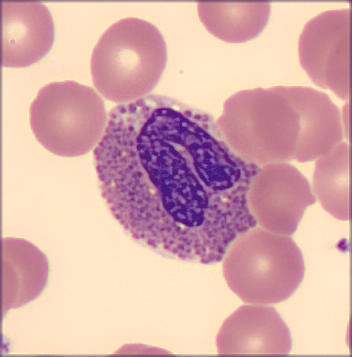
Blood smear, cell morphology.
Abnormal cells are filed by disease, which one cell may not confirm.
The cell is an eosinophil.